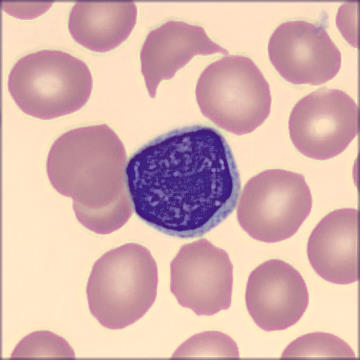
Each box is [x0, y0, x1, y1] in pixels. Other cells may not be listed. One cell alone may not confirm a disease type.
Peripheral blood smear.
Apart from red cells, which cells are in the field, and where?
Chronic lymphocytic leukemia cell: [125, 122, 240, 239]